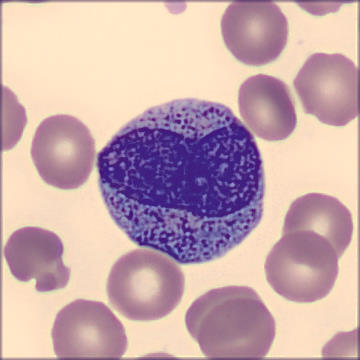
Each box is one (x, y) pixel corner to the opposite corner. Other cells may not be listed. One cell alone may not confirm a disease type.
Peripheral blood smear.
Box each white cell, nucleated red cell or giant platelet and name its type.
Acute promyelocytic leukemia (AML-M3) cell: (94, 96) to (269, 267)